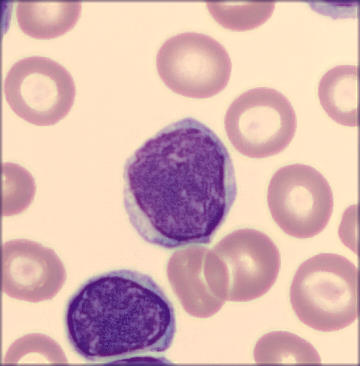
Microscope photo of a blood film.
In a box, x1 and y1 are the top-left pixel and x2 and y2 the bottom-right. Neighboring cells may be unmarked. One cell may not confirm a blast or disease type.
x1=0 y1=1 x2=15 y2=49: chronic lymphocytic leukemia cell
x1=62 y1=265 x2=177 y2=364: chronic lymphocytic leukemia cell
x1=122 y1=118 x2=237 y2=250: chronic lymphocytic leukemia cell
x1=293 y1=1 x2=357 y2=21: chronic lymphocytic leukemia cell
4 cells are marked: chronic lymphocytic leukemia cell (4).